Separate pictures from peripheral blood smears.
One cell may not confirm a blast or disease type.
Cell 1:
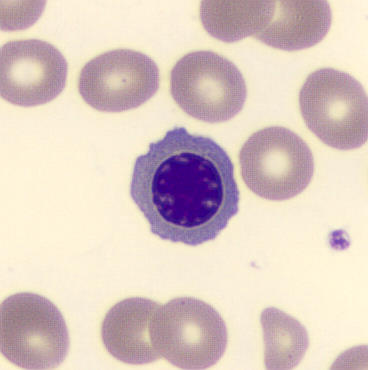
Erythroblast.
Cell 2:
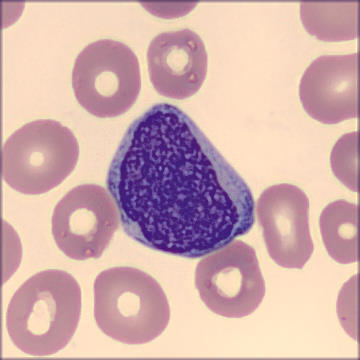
Undifferentiated blast.
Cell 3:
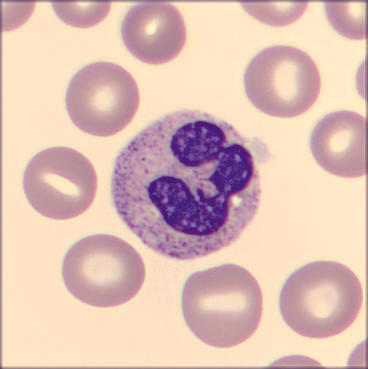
Neutrophil.